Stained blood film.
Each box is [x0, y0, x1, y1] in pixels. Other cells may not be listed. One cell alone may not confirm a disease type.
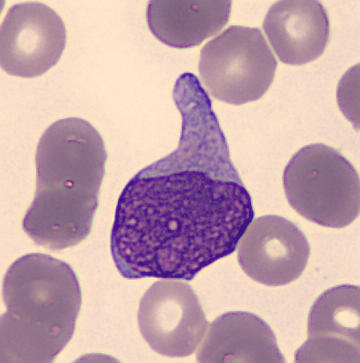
Myeloblast: [103, 58, 248, 214]